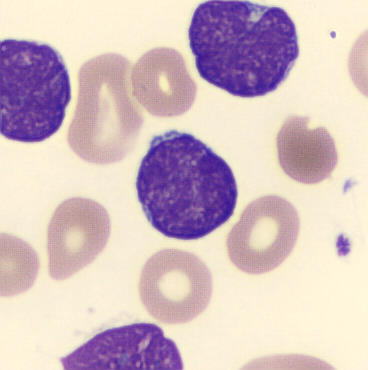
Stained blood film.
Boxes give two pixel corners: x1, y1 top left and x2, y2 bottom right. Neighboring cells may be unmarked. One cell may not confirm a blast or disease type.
x1=134 y1=127 x2=238 y2=241: mantle cell lymphoma cell
x1=187 y1=0 x2=300 y2=101: mantle cell lymphoma cell